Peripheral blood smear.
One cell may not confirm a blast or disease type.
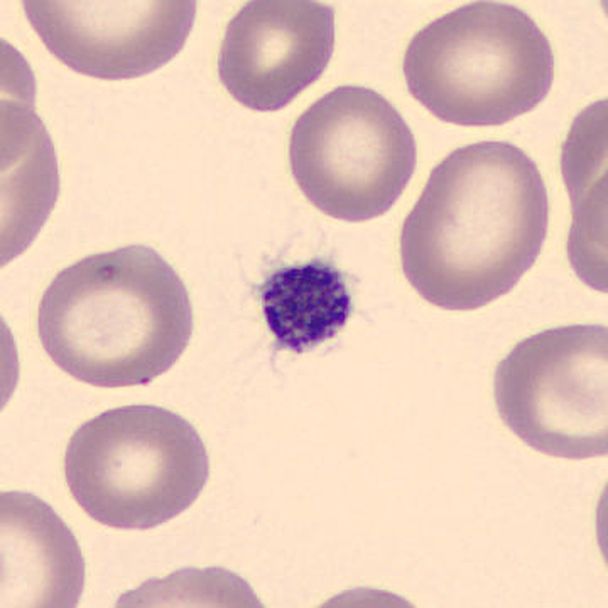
Giant platelet.